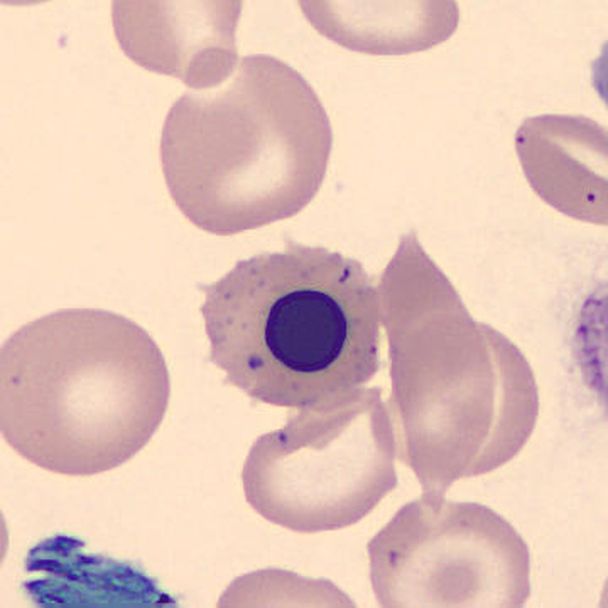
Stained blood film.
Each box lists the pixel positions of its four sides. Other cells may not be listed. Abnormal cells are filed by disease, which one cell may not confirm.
left=202, top=240, right=380, bottom=410: erythroblast